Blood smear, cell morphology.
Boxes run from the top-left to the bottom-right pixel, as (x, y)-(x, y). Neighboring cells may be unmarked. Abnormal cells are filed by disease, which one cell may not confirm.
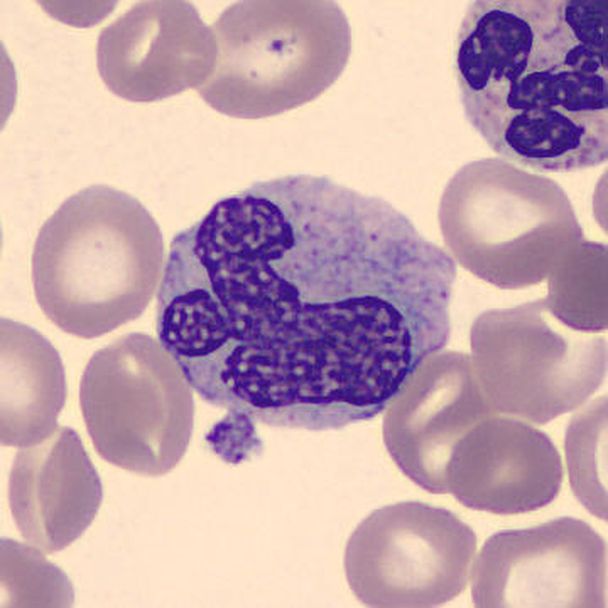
Monocyte: (155, 169)-(455, 432)